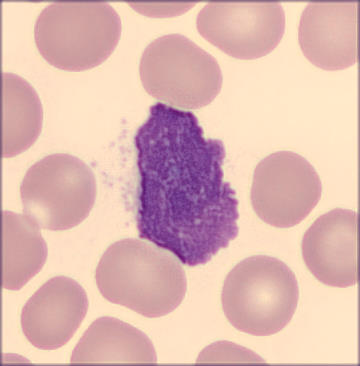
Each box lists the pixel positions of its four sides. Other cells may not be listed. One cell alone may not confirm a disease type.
Microscope photo of a blood film.
left=129, top=102, right=240, bottom=267: lysed cell